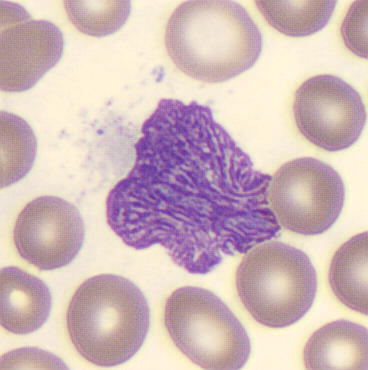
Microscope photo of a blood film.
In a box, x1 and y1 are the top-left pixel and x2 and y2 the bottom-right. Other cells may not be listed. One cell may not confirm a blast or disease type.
x1=104 y1=97 x2=283 y2=276: lysed cell